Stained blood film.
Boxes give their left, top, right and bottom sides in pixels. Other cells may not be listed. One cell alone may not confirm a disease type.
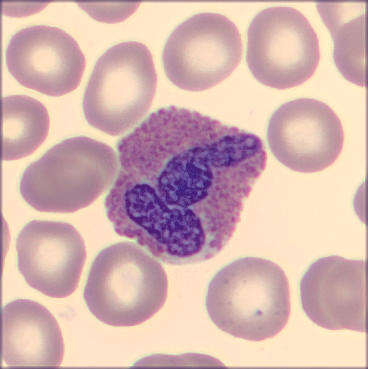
Eosinophil: left=104, top=106, right=266, bottom=266